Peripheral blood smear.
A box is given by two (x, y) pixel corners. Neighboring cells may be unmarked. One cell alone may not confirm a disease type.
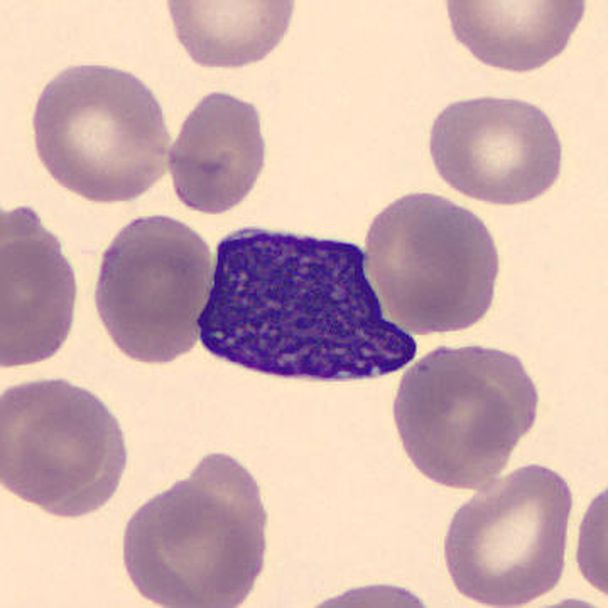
(190, 213)-(406, 377): lysed cell